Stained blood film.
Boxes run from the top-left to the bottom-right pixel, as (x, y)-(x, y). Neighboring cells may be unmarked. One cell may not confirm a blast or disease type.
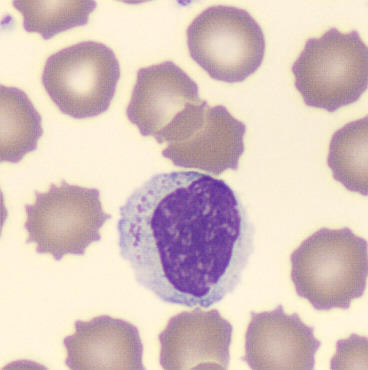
Large granular lymphocyte: (114, 166)-(255, 310)